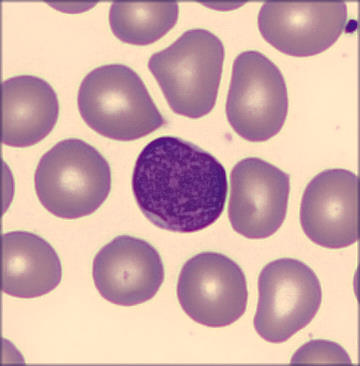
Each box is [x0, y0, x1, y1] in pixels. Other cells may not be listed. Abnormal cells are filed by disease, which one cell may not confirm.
Stained blood film.
Follicular lymphoma cell: [130, 135, 227, 234]